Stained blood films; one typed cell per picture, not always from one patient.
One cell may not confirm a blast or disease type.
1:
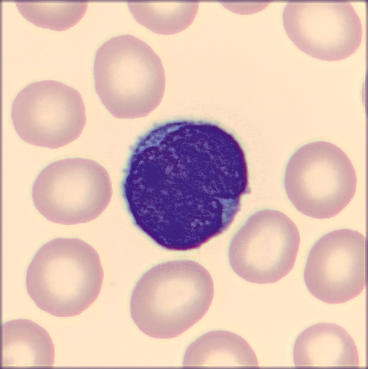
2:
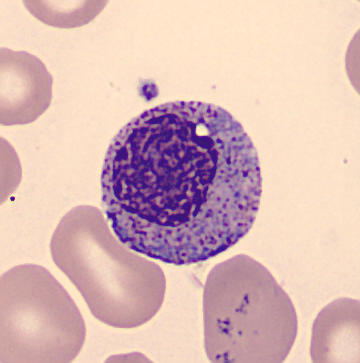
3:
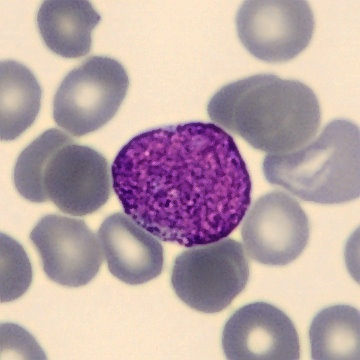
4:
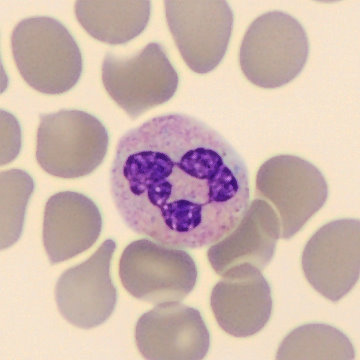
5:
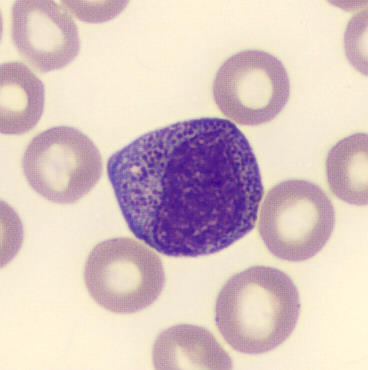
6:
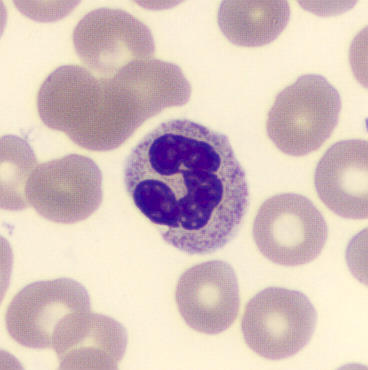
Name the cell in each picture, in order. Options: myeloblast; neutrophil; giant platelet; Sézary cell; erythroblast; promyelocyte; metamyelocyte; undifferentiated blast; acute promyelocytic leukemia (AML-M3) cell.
1: Sézary cell
2: promyelocyte
3: undifferentiated blast
4: neutrophil
5: promyelocyte
6: neutrophil